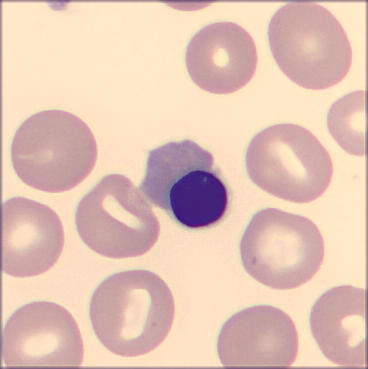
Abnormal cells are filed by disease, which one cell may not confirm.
Stained blood film.
Erythroblast.